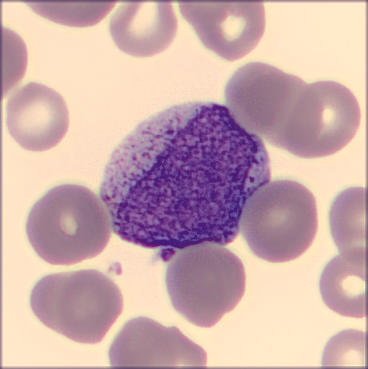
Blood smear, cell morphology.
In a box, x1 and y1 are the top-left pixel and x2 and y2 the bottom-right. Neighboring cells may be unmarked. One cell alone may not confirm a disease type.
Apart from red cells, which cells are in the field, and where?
Myelocyte: x1=98 y1=99 x2=270 y2=254